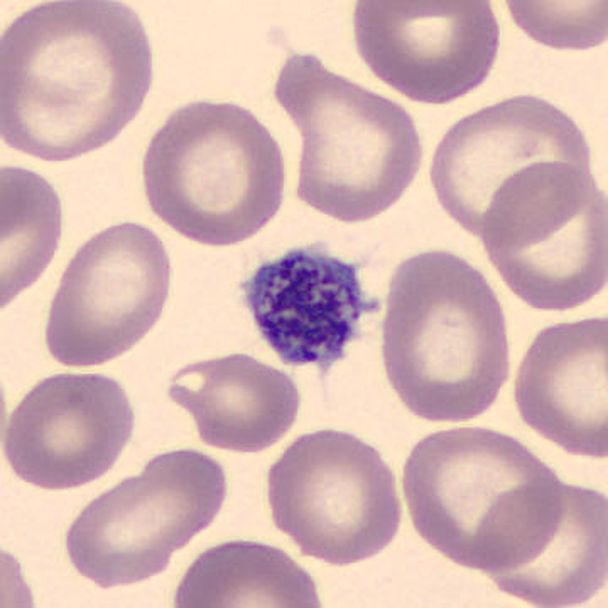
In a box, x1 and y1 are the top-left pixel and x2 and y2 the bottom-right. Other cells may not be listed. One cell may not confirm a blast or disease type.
Blood smear, cell morphology.
Giant platelet: x1=254 y1=249 x2=358 y2=369